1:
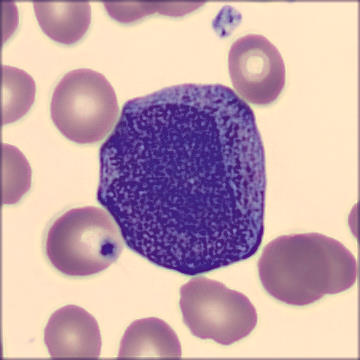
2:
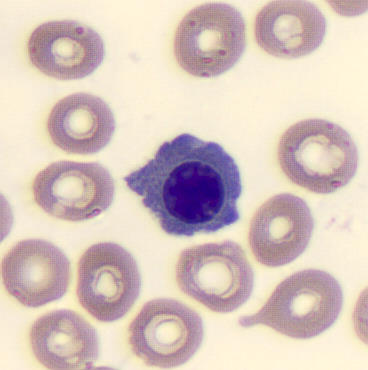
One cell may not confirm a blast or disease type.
Stained blood films; one typed cell per picture, not always from one patient.
1: acute promyelocytic leukemia (AML-M3) cell
2: erythroblast